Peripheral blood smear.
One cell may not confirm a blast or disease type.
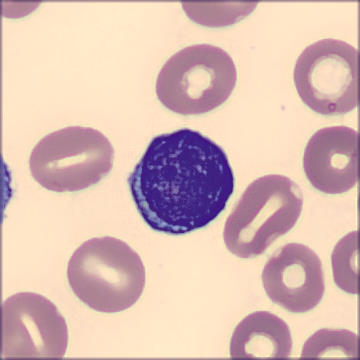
This is a lymphocyte.